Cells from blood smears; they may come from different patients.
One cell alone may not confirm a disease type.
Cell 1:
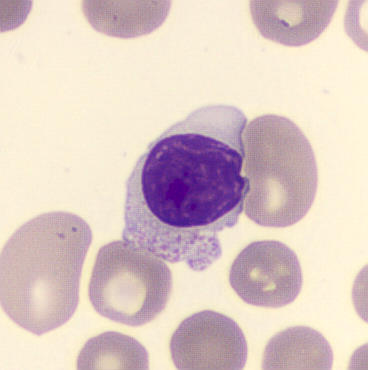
Large granular lymphocyte.
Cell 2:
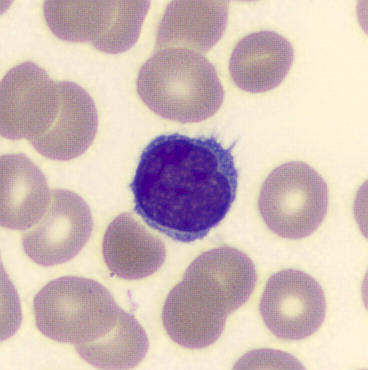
Lymphocyte.
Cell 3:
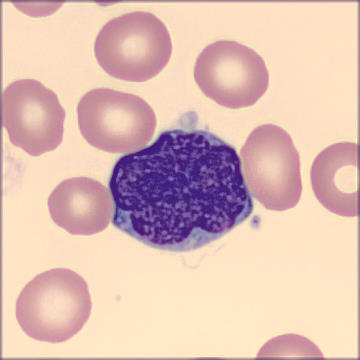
Undifferentiated blast.
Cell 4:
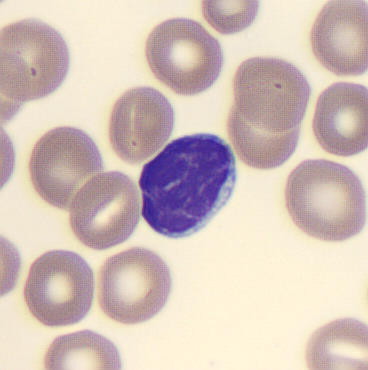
Chronic lymphocytic leukemia cell.
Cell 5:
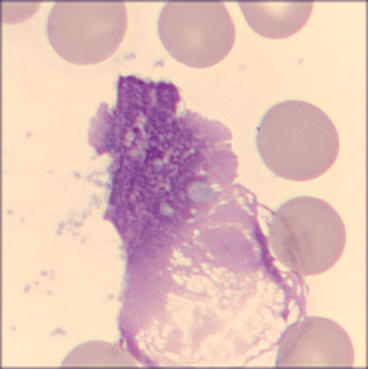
Lysed cell.
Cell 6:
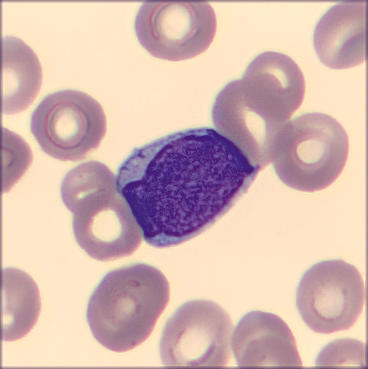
Myeloblast.